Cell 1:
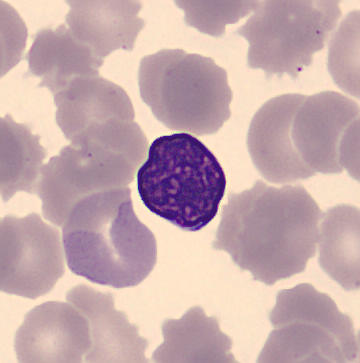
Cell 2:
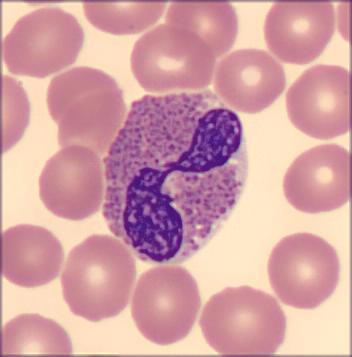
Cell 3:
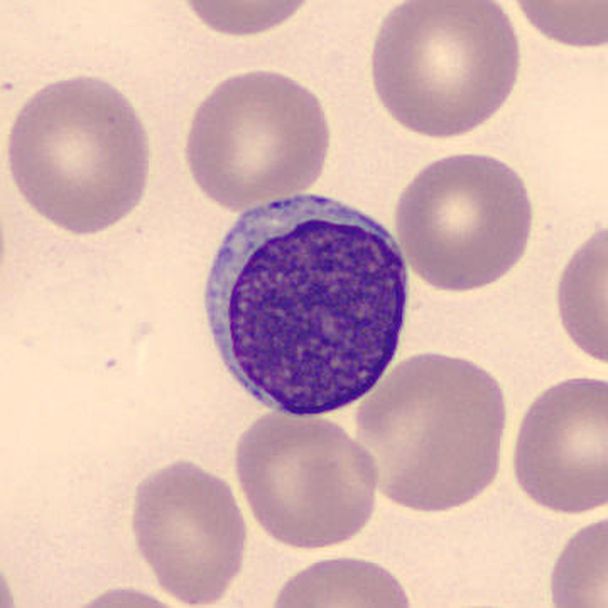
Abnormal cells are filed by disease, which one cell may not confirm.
Separate pictures from peripheral blood smears.
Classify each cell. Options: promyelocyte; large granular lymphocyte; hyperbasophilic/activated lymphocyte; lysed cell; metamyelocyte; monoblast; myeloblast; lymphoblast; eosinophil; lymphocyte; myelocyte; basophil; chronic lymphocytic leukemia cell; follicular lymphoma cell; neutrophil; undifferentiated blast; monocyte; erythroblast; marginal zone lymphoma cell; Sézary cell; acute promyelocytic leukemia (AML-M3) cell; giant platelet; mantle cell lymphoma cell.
Cell 1: follicular lymphoma cell
Cell 2: eosinophil
Cell 3: marginal zone lymphoma cell